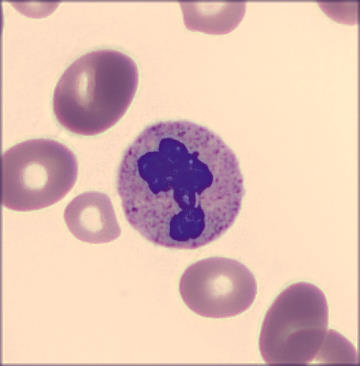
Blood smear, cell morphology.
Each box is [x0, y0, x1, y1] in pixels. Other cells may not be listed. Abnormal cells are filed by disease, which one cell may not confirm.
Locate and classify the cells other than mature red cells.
Neutrophil: [115, 118, 244, 250]